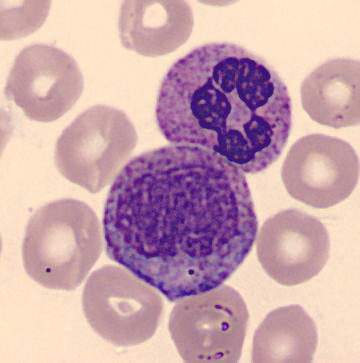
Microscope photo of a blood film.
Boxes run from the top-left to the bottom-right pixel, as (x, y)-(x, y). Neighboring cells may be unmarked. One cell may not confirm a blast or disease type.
(100, 143)-(257, 299): myelocyte